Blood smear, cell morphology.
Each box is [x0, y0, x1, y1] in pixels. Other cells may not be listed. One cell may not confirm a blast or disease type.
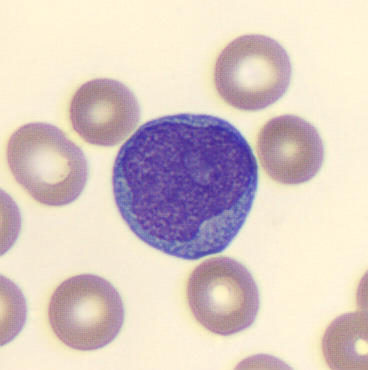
Myeloblast: [109, 109, 262, 262]